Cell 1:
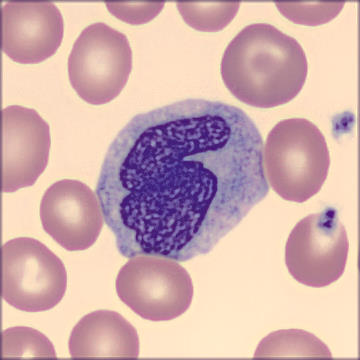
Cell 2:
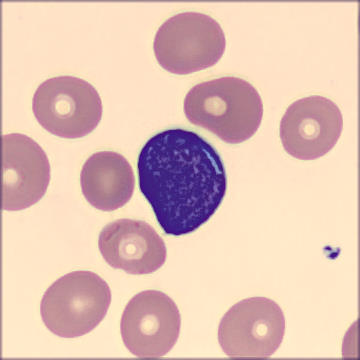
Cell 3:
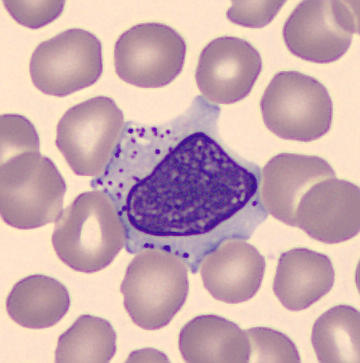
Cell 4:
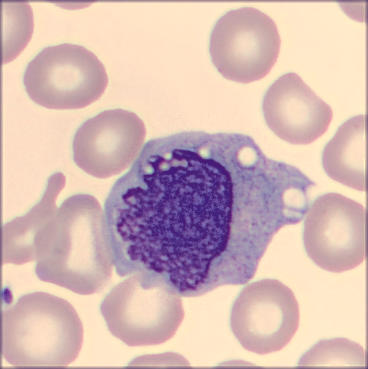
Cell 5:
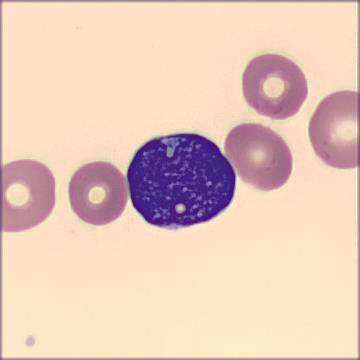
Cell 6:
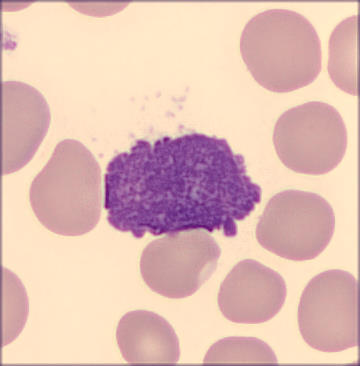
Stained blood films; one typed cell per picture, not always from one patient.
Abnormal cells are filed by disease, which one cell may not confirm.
Cell 1: monocyte
Cell 2: lymphoblast
Cell 3: large granular lymphocyte
Cell 4: monocyte
Cell 5: lymphoblast
Cell 6: lysed cell